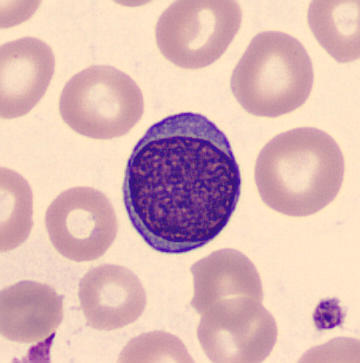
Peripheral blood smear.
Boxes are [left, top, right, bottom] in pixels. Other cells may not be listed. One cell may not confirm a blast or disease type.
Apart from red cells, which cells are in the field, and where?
Marginal zone lymphoma cell: [122, 110, 242, 256]